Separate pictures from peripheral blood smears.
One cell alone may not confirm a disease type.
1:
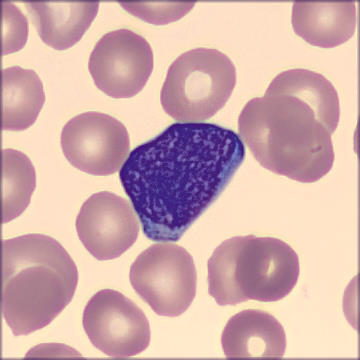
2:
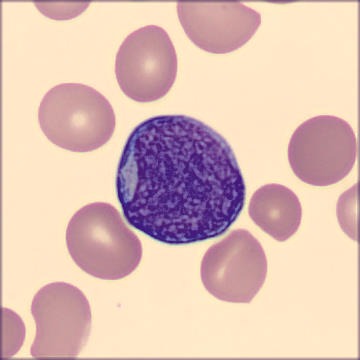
1: lymphoblast
2: undifferentiated blast